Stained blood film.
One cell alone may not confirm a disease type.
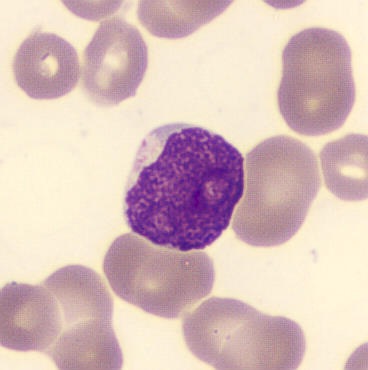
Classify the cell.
Myeloblast or undifferentiated blast (labeled differently on repeated readings).